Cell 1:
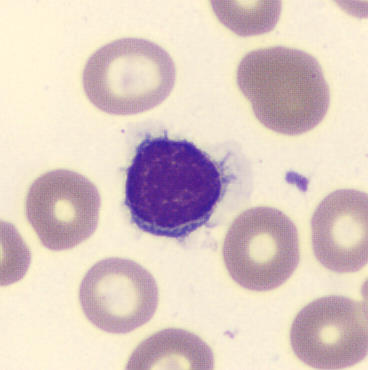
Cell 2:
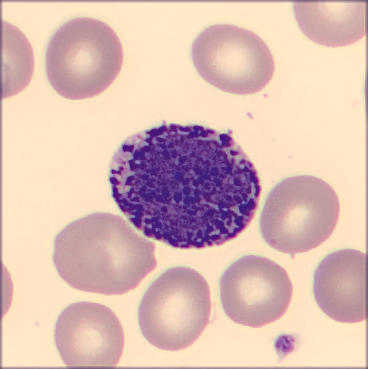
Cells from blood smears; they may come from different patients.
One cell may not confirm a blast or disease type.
Cell 1: lymphocyte
Cell 2: basophil